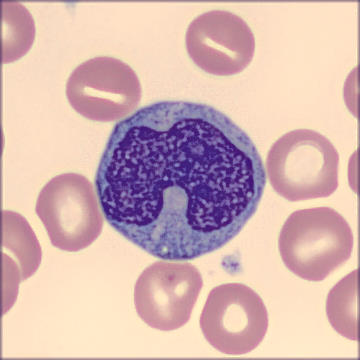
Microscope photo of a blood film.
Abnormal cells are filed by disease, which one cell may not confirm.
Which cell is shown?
Monocyte.